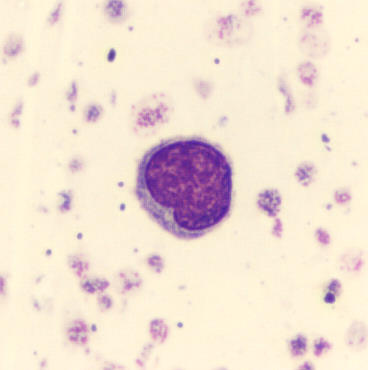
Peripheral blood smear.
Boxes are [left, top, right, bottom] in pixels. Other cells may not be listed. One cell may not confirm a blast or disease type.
Sézary cell: [133, 134, 236, 240]